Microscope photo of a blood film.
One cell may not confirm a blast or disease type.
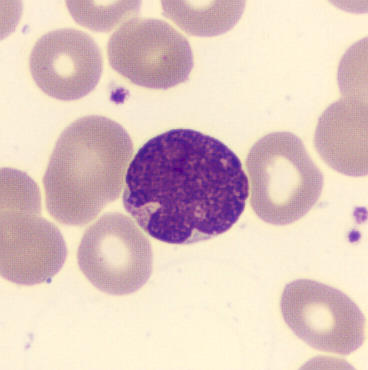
Cell type: myeloblast.